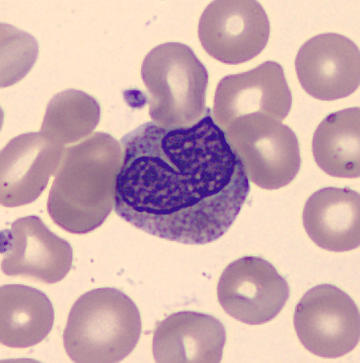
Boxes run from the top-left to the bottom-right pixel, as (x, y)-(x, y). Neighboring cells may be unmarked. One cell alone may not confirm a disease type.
Stained blood film.
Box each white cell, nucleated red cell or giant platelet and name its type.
Metamyelocyte: (111, 109)-(250, 247)